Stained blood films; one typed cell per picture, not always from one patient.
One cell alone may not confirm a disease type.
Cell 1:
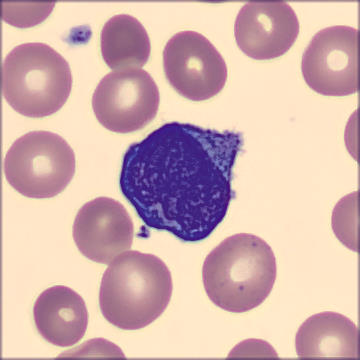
Acute promyelocytic leukemia (AML-M3) cell.
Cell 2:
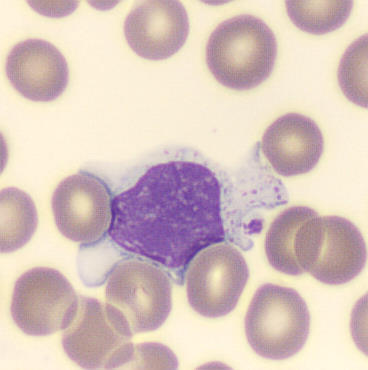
Large granular lymphocyte.
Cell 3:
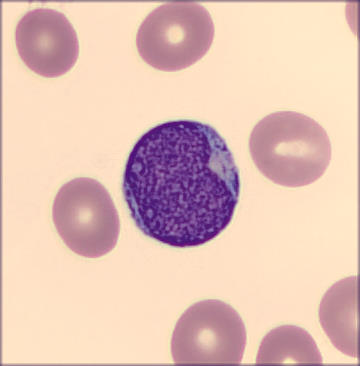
Lymphoblast.